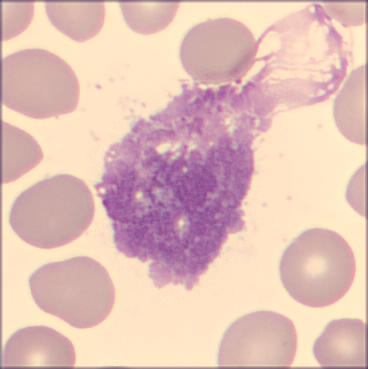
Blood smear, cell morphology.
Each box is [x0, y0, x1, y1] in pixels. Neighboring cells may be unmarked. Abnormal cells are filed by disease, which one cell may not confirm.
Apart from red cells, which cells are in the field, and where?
Lysed cell: [95, 82, 261, 293]